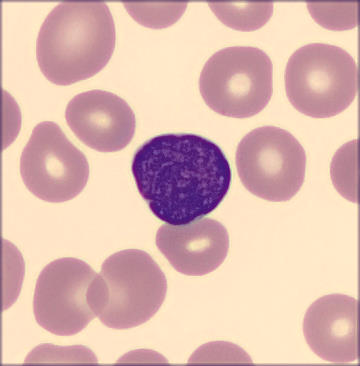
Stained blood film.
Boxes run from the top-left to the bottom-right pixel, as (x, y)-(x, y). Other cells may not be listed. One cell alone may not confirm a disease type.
(130, 131)-(231, 224): follicular lymphoma cell